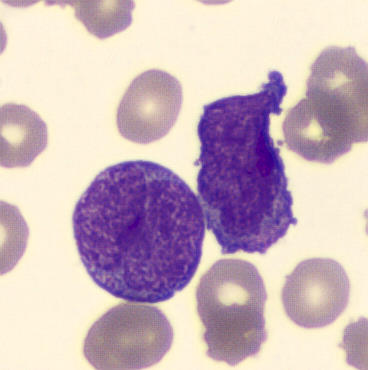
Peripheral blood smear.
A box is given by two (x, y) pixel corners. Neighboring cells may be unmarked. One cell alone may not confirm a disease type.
Acute promyelocytic leukemia (AML-M3) cell: (69, 156)-(206, 305)
Acute promyelocytic leukemia (AML-M3) cell: (192, 79)-(295, 259)